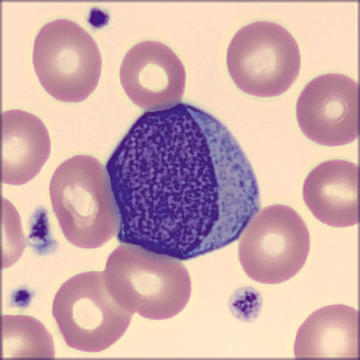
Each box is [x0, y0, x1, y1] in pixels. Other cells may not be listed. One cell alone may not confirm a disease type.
Peripheral blood smear.
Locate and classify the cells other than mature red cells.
Myeloblast: [103, 101, 261, 260]